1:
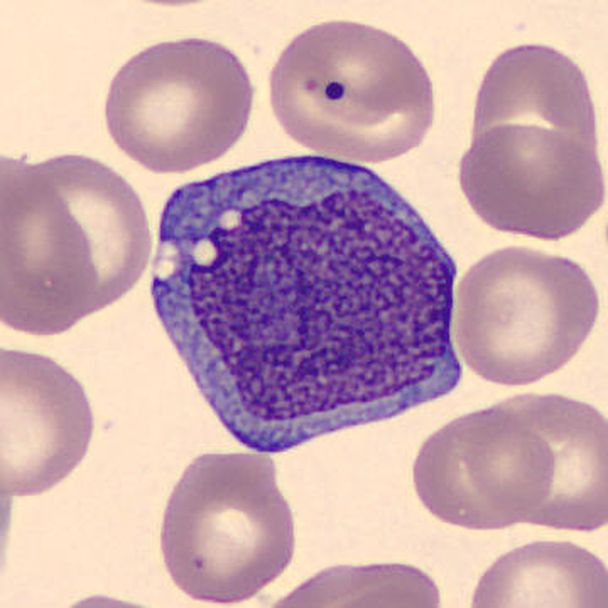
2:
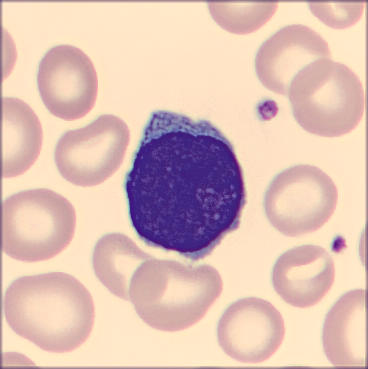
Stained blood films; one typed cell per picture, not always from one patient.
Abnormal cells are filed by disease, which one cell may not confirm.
1: myeloblast
2: Sézary cell